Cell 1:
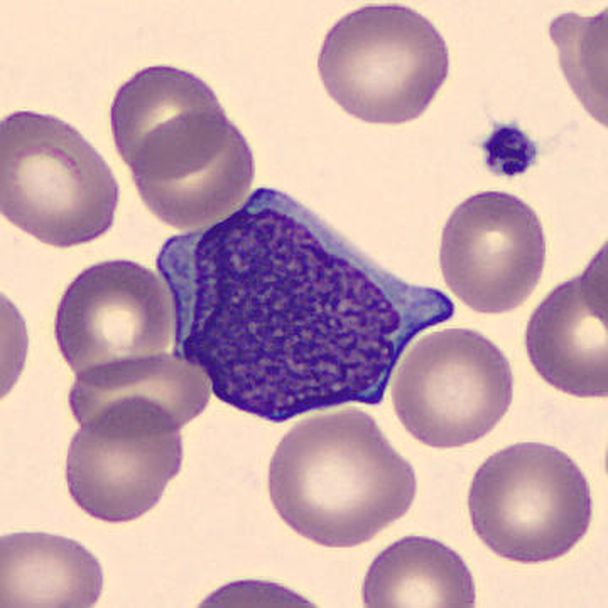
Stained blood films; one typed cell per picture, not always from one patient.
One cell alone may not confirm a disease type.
Myeloblast.
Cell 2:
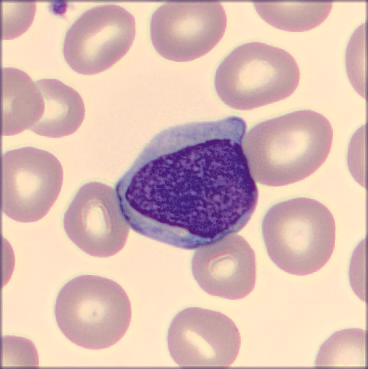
Chronic lymphocytic leukemia cell.
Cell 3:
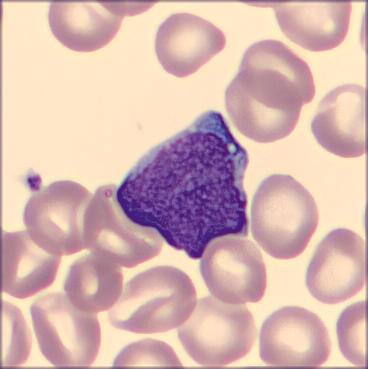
Lymphoblast.